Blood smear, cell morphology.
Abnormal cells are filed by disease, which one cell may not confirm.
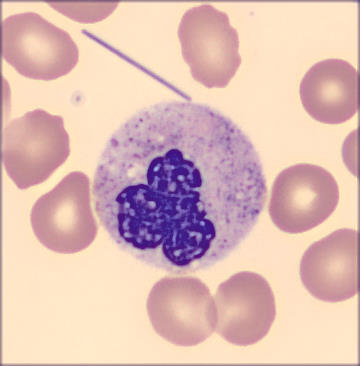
Neutrophil.